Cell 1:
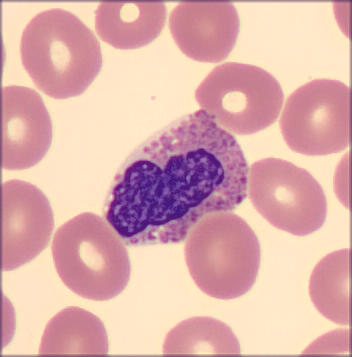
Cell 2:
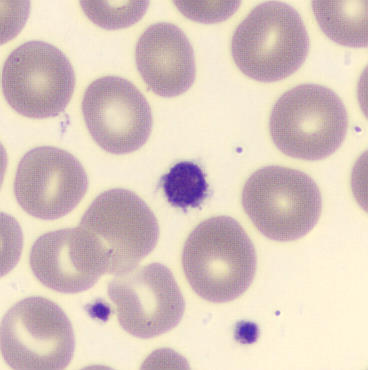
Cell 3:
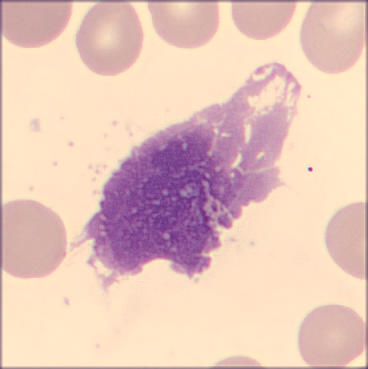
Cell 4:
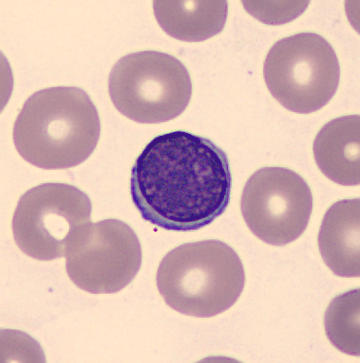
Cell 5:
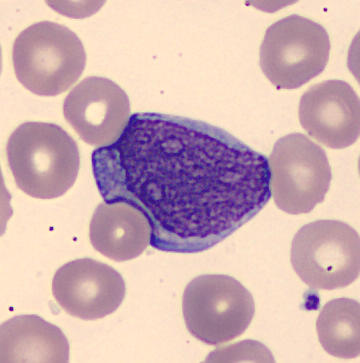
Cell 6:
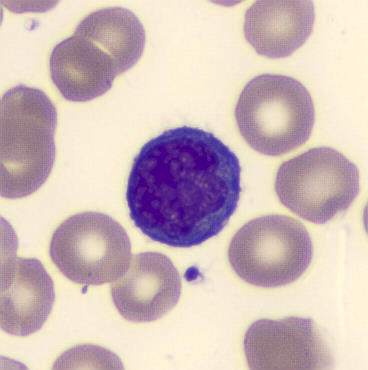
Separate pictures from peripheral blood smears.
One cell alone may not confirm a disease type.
Cell 1: eosinophil
Cell 2: giant platelet
Cell 3: lysed cell
Cell 4: chronic lymphocytic leukemia cell
Cell 5: myeloblast
Cell 6: lymphocyte